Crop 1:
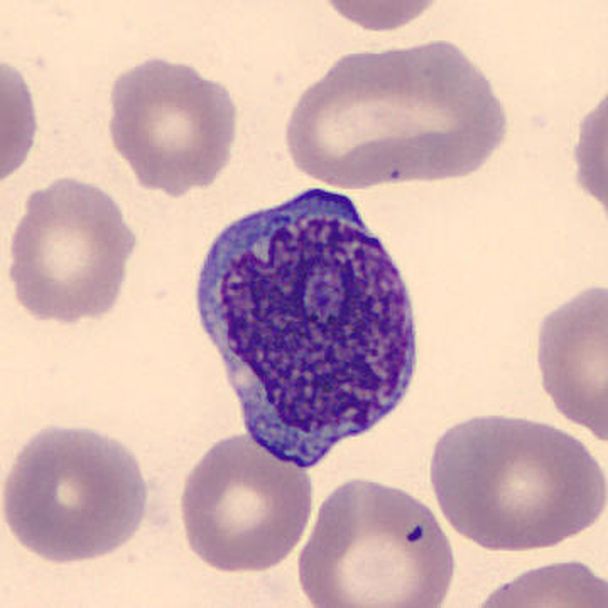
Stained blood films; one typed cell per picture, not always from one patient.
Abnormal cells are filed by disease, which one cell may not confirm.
Myeloblast.
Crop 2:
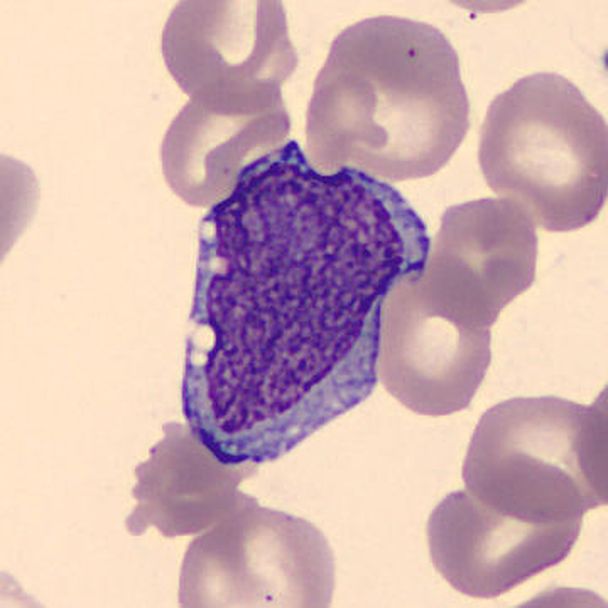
Myeloblast.